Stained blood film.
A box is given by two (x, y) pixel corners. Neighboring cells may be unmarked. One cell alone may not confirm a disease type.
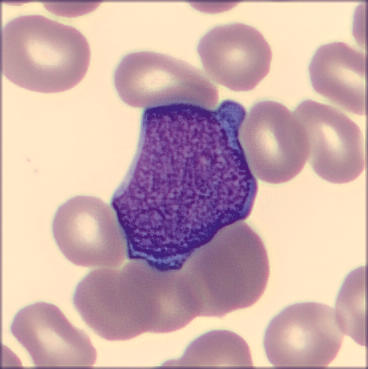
Myeloblast: (109, 102)-(257, 272)